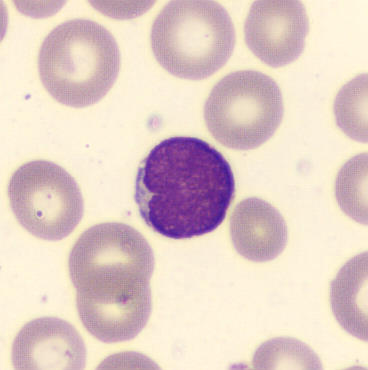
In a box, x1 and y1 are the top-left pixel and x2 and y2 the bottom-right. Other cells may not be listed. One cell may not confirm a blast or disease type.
Stained blood film.
x1=133 y1=135 x2=236 y2=240: mantle cell lymphoma cell